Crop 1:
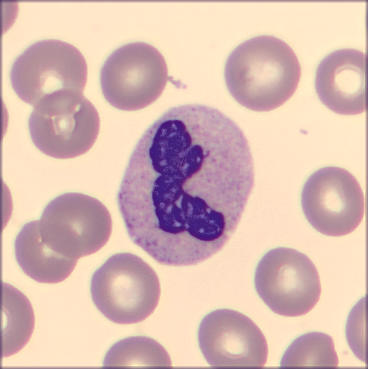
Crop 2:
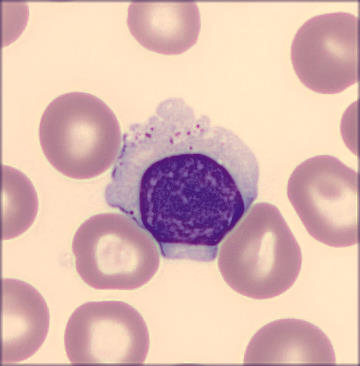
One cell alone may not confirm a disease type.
Separate pictures from peripheral blood smears.
Crop 1: neutrophil
Crop 2: large granular lymphocyte